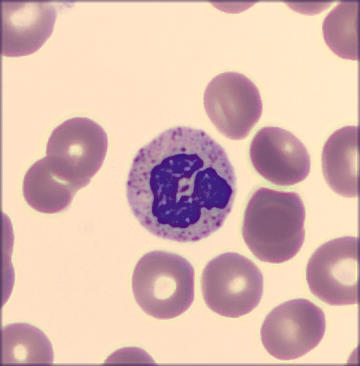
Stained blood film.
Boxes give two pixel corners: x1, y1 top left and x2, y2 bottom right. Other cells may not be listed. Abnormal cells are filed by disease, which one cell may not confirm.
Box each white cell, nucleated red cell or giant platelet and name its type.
Neutrophil: x1=125 y1=124 x2=237 y2=245